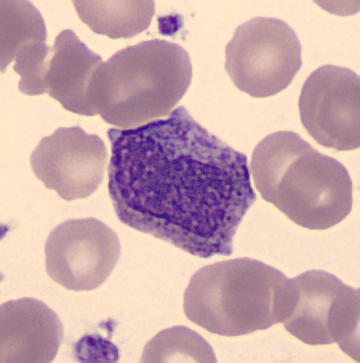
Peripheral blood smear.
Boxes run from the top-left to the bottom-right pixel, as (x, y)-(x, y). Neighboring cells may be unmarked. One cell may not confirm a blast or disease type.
Myelocyte: (104, 106)-(253, 259)